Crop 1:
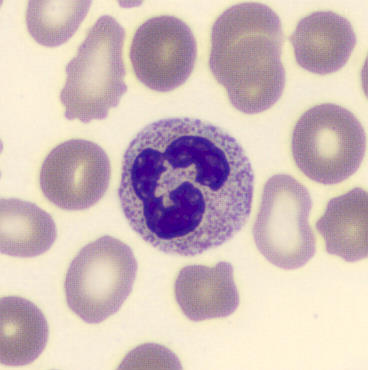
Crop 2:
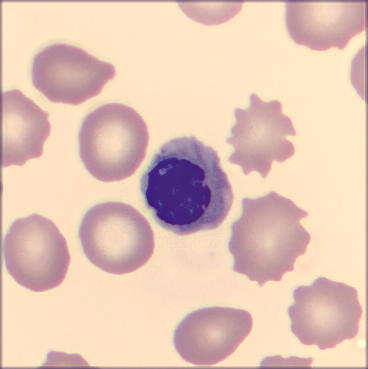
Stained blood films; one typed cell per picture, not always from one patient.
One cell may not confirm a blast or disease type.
Crop 1: neutrophil
Crop 2: erythroblast